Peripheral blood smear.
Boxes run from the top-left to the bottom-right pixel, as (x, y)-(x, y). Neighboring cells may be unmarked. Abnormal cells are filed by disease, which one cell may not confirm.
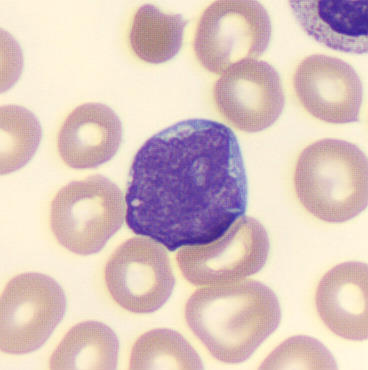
Lymphoblast: (123, 114)-(253, 253)